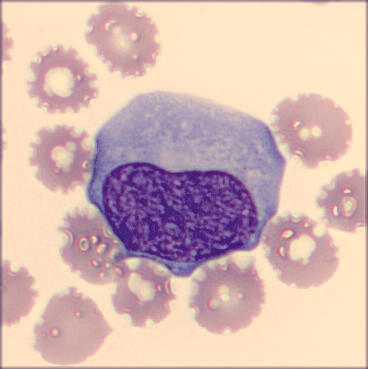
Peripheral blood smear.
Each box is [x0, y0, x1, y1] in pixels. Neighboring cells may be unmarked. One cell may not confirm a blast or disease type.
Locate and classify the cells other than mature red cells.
Hyperbasophilic/activated lymphocyte: [87, 88, 286, 278]